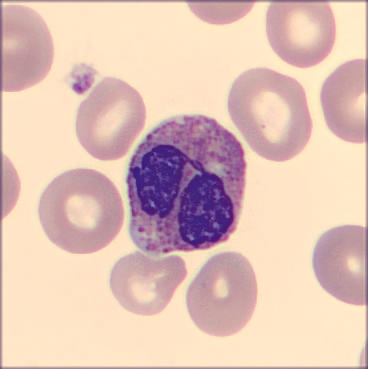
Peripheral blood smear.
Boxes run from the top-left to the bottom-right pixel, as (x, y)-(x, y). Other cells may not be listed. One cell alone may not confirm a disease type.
Eosinophil: (124, 114)-(248, 256)